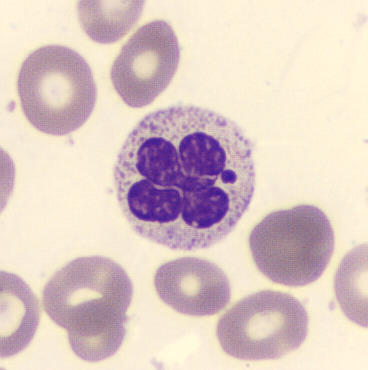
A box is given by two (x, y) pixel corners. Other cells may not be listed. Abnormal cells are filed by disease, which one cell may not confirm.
Blood smear, cell morphology.
(111, 101)-(258, 253): neutrophil